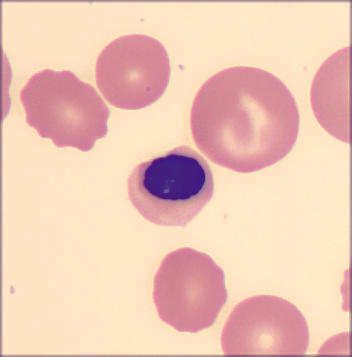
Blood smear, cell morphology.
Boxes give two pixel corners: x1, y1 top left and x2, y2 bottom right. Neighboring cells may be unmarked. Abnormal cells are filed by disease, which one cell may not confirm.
Erythroblast: x1=125 y1=146 x2=215 y2=226